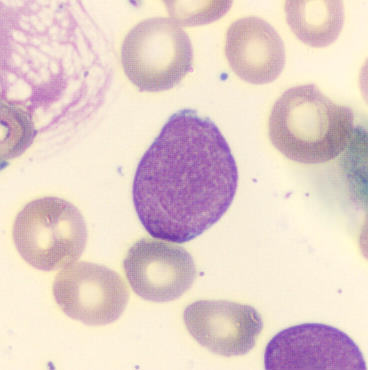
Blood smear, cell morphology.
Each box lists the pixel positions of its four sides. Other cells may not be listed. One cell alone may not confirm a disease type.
Lymphoblast: left=129, top=106, right=241, bottom=244
Lymphoblast: left=257, top=308, right=361, bottom=361